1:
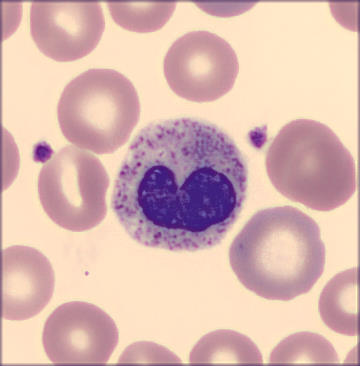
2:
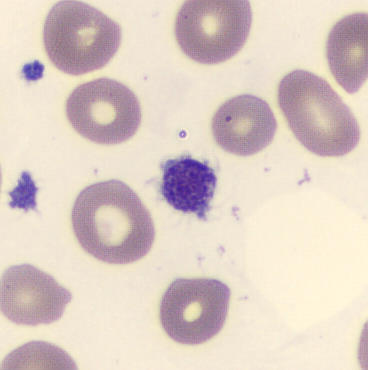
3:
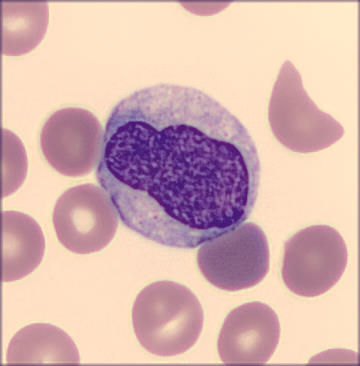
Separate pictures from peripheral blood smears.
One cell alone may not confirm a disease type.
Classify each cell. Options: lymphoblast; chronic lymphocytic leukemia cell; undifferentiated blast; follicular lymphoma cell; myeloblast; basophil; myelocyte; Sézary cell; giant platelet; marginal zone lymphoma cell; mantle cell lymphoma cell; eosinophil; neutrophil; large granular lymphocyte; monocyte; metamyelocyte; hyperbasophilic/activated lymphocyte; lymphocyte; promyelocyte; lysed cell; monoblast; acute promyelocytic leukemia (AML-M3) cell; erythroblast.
1: neutrophil
2: giant platelet
3: monocyte